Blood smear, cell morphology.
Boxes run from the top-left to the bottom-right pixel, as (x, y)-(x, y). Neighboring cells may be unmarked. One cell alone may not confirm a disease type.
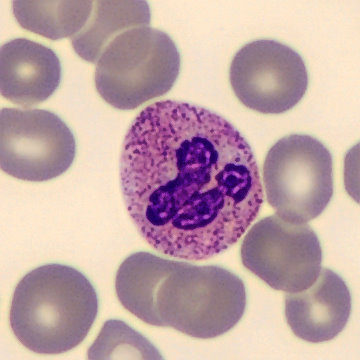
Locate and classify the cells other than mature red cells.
Neutrophil: (116, 97)-(265, 263)